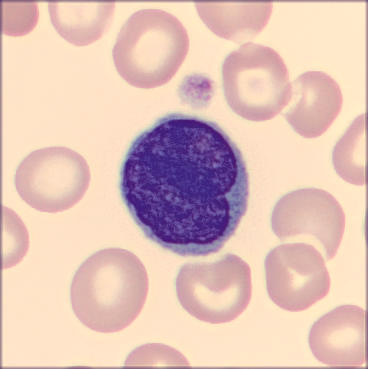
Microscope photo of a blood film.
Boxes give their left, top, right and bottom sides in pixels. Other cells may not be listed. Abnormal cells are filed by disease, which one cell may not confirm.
left=116, top=112, right=251, bottom=259: Sézary cell